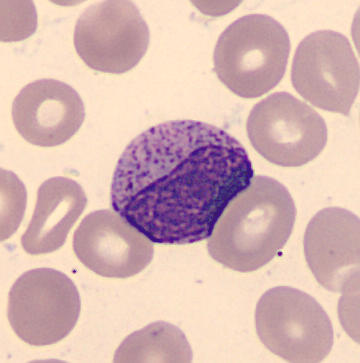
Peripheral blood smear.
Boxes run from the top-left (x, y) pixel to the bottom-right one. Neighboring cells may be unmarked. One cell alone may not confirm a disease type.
Metamyelocyte: (109, 117) to (254, 246)